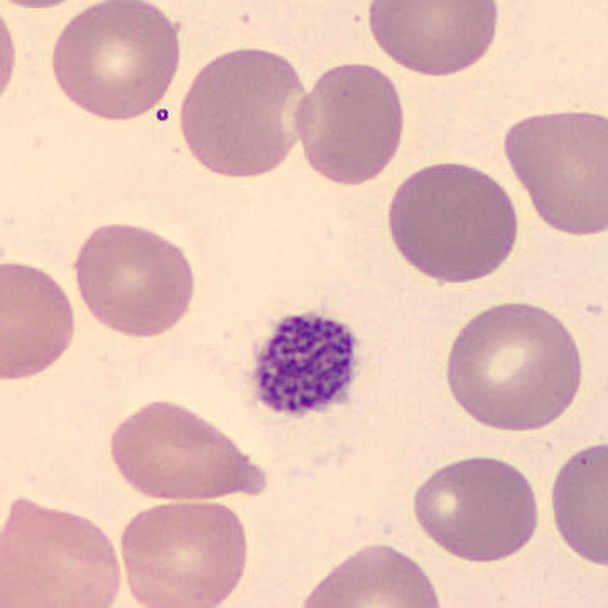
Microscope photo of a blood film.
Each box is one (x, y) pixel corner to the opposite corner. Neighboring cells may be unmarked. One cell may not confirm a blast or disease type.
(252, 312) to (362, 412): giant platelet